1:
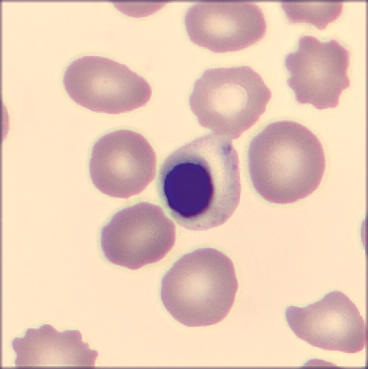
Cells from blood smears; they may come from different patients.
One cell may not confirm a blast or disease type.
Erythroblast.
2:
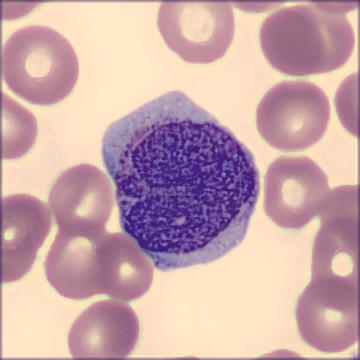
Acute promyelocytic leukemia (AML-M3) cell.
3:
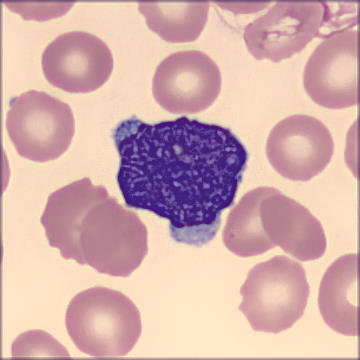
Undifferentiated blast.